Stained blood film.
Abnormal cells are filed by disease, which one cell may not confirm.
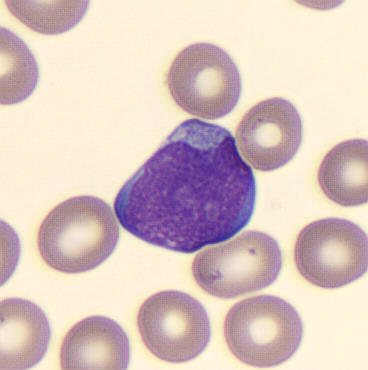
Lymphoblast.